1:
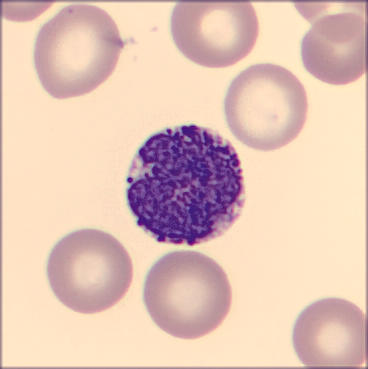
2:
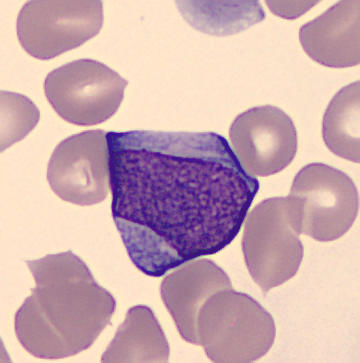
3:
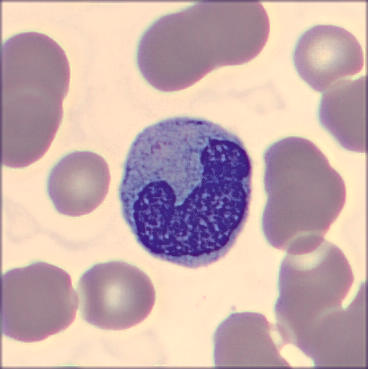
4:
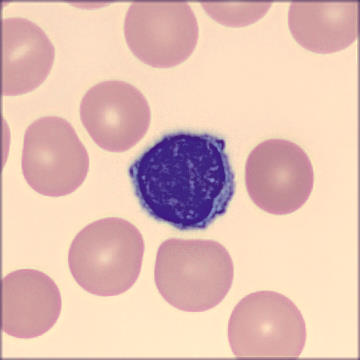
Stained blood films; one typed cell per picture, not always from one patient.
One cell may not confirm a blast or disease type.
1: basophil
2: myeloblast
3: monocyte
4: chronic lymphocytic leukemia cell